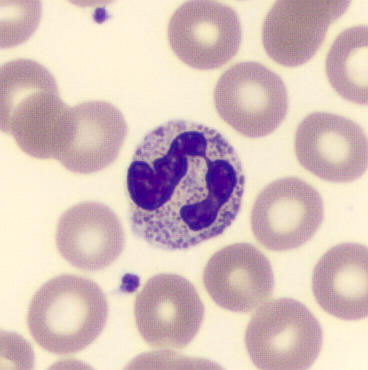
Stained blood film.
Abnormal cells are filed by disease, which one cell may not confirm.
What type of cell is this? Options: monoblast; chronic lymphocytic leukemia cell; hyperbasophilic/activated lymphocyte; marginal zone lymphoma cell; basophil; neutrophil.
Neutrophil.